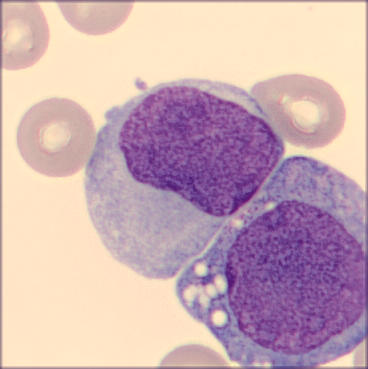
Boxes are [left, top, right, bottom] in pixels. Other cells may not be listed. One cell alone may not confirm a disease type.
Peripheral blood smear.
Monoblast: [82, 79, 281, 281]
Monoblast: [183, 156, 362, 365]